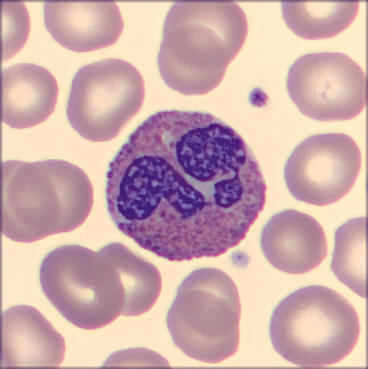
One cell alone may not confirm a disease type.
Stained blood film.
Eosinophil.